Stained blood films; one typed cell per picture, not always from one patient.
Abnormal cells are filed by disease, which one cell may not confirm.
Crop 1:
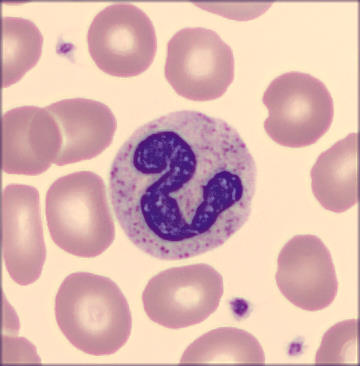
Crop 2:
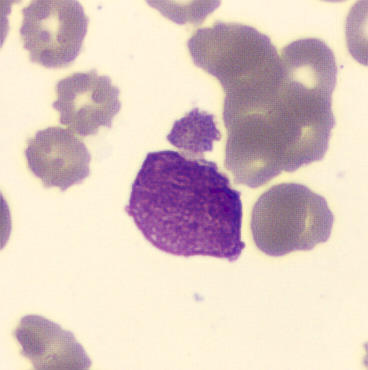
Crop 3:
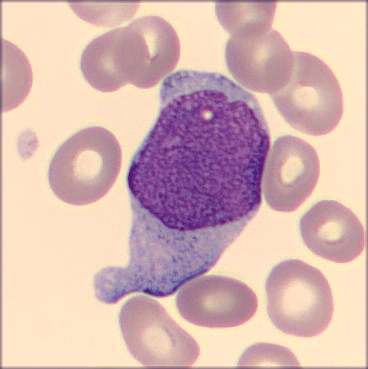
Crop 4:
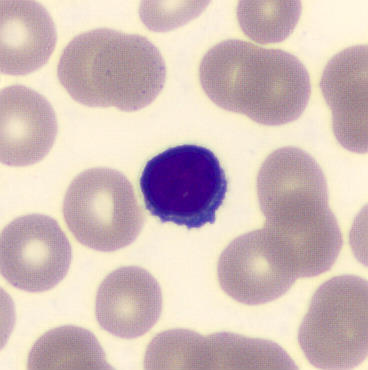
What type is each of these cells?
Crop 1: neutrophil
Crop 2: acute promyelocytic leukemia (AML-M3) cell
Crop 3: acute promyelocytic leukemia (AML-M3) cell
Crop 4: lymphocyte